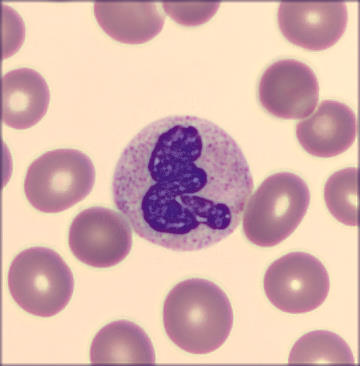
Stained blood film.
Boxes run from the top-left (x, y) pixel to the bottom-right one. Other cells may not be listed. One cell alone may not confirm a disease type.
Neutrophil: (110, 113) to (254, 255)